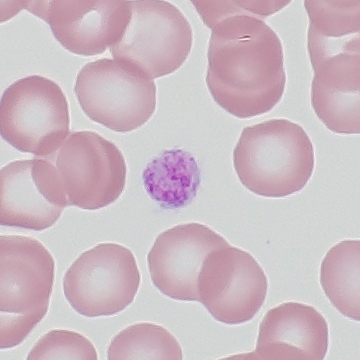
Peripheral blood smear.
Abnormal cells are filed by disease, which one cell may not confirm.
Classified as a giant platelet.